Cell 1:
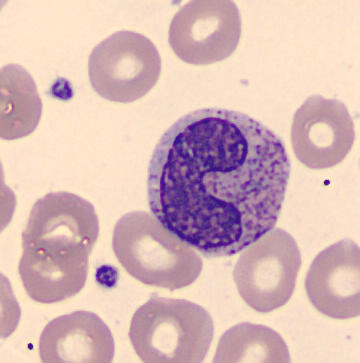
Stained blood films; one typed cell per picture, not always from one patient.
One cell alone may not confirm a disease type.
Metamyelocyte.
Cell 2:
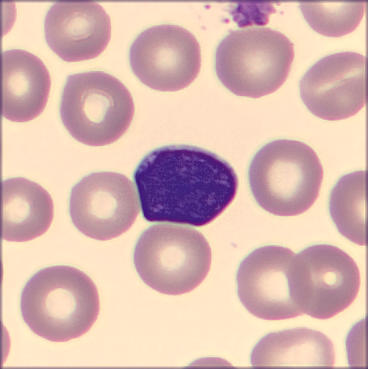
Follicular lymphoma cell.